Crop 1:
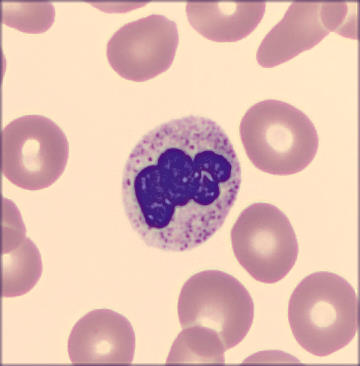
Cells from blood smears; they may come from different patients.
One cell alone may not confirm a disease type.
Neutrophil.
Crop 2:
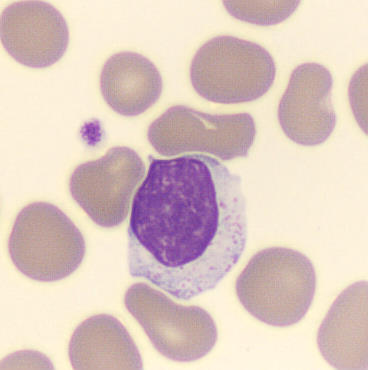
Large granular lymphocyte.